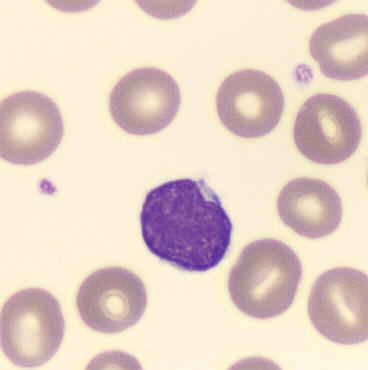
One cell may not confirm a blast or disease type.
Blood smear, cell morphology.
This is a follicular lymphoma cell.